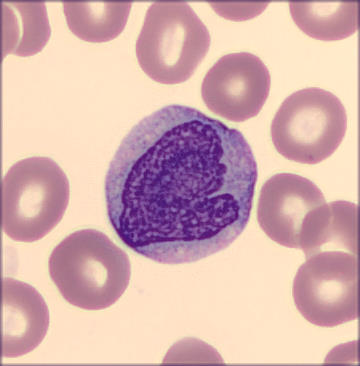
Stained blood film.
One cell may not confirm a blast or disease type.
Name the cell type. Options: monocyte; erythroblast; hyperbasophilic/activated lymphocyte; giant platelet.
This is a monocyte.